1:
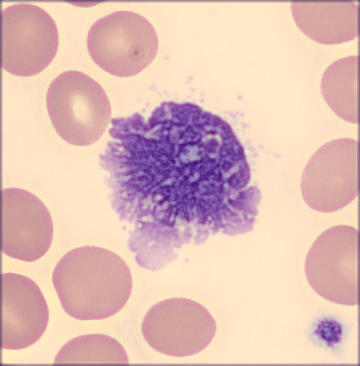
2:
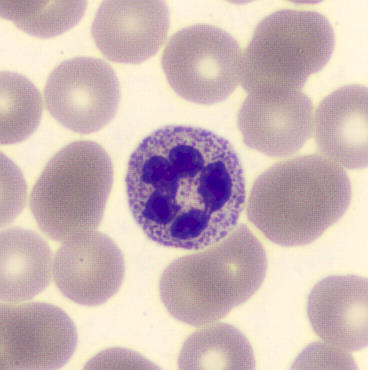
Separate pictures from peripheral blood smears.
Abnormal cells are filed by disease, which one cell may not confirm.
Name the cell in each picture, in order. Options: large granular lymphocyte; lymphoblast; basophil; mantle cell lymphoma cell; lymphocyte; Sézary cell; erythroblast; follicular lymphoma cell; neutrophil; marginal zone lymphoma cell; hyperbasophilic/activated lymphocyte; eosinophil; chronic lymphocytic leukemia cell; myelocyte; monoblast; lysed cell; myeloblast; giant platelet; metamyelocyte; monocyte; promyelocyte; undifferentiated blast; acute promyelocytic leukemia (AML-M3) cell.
1: lysed cell
2: neutrophil